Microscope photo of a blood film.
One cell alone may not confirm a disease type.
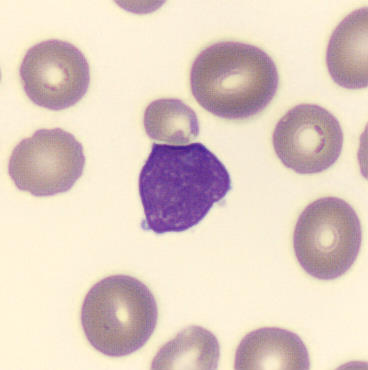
Undifferentiated blast.